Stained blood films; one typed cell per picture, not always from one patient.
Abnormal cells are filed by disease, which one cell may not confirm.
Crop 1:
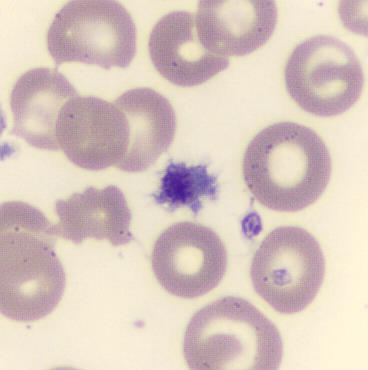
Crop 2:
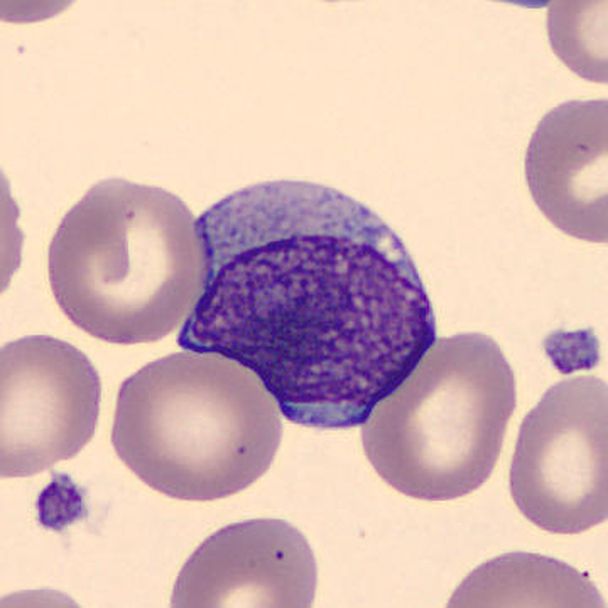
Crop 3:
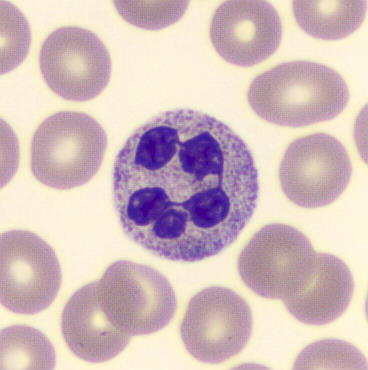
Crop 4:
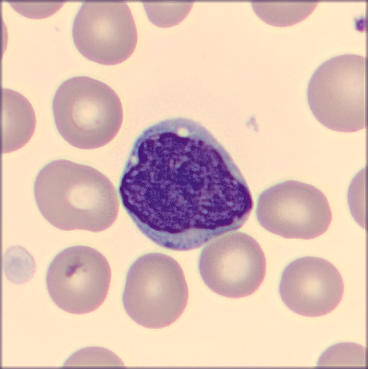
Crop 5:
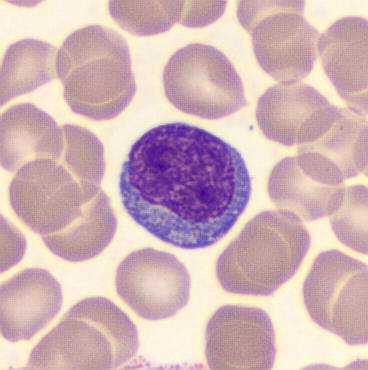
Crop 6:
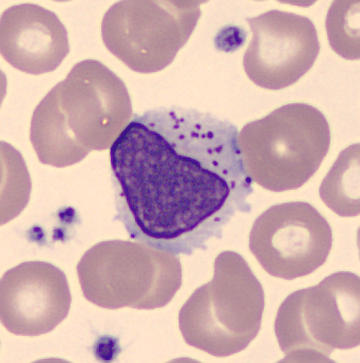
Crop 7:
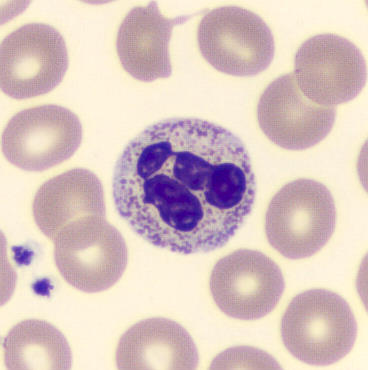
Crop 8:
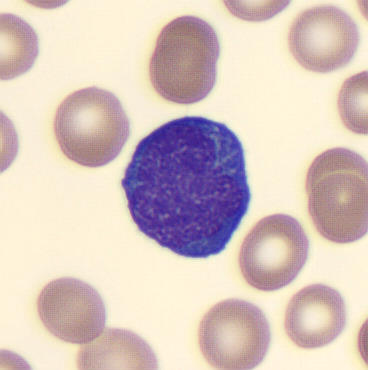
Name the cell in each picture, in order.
Crop 1: giant platelet
Crop 2: myeloblast
Crop 3: neutrophil
Crop 4: chronic lymphocytic leukemia cell
Crop 5: hyperbasophilic/activated lymphocyte
Crop 6: large granular lymphocyte
Crop 7: neutrophil
Crop 8: hyperbasophilic/activated lymphocyte